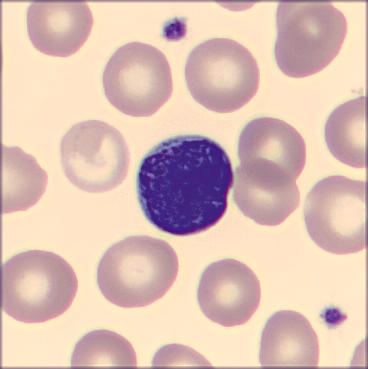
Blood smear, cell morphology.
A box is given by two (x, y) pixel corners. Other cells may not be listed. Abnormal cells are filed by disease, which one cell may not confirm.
Chronic lymphocytic leukemia cell: (134, 132)-(232, 237)